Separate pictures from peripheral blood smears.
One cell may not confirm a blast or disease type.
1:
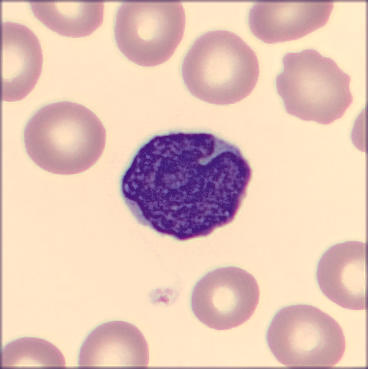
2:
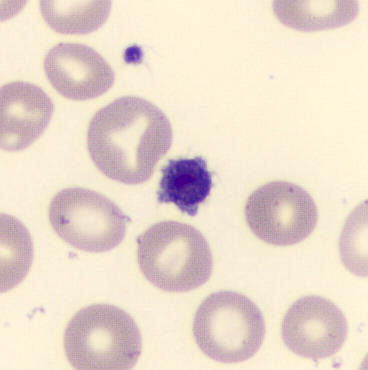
1: lymphoblast
2: giant platelet